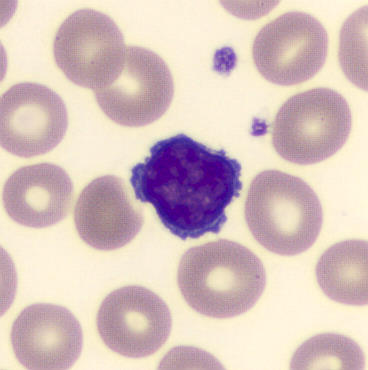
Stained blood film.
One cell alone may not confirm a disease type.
The cell is a lymphocyte.